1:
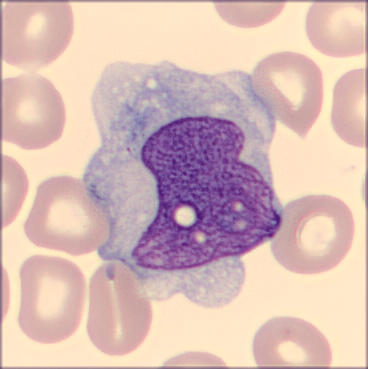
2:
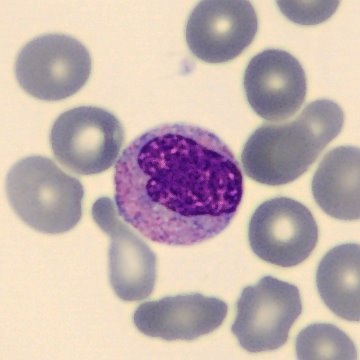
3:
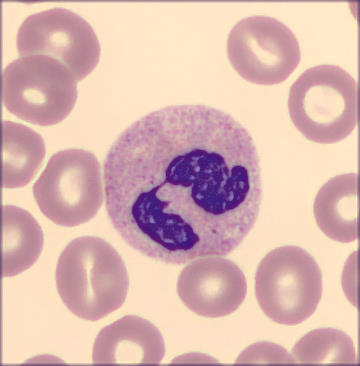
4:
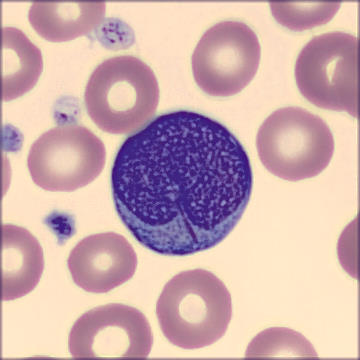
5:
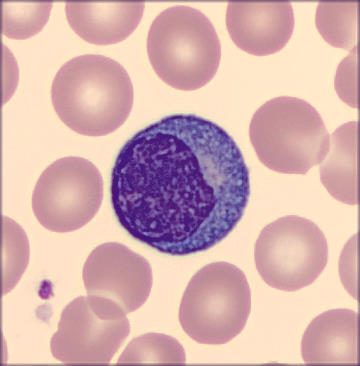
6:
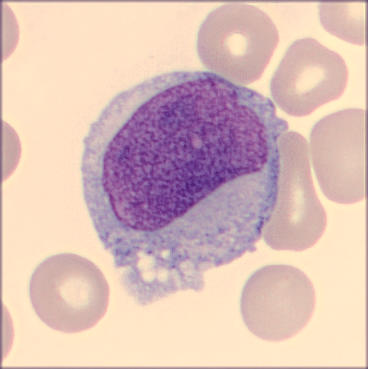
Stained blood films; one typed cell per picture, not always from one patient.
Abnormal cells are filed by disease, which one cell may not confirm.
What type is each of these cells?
1: monoblast
2: metamyelocyte
3: neutrophil
4: myeloblast
5: hyperbasophilic/activated lymphocyte
6: monoblast